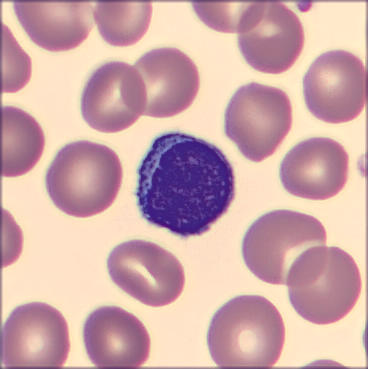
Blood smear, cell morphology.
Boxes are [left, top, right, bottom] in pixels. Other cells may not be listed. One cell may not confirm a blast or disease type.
[133, 127, 234, 238]: lymphocyte